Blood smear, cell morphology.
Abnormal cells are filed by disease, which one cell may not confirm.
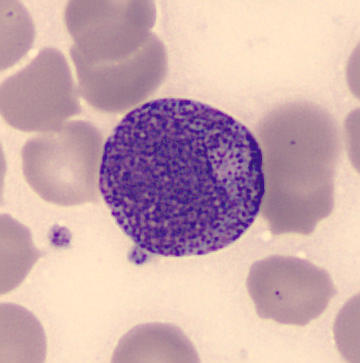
Promyelocyte.